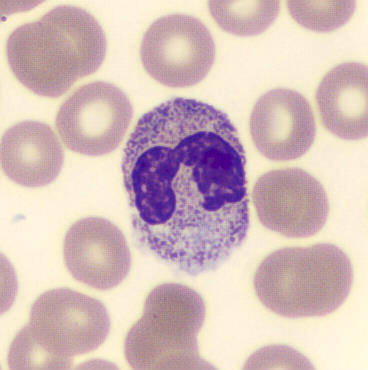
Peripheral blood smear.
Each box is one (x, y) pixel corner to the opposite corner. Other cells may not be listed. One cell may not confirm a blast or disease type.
Neutrophil: (119, 96) to (255, 278)